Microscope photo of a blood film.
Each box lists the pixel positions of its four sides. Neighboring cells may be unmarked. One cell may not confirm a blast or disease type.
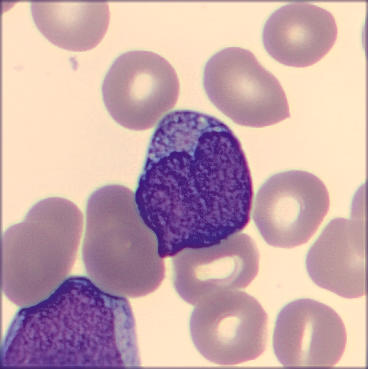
left=11, top=271, right=137, bottom=369: myeloblast
left=133, top=106, right=253, bottom=258: myeloblast